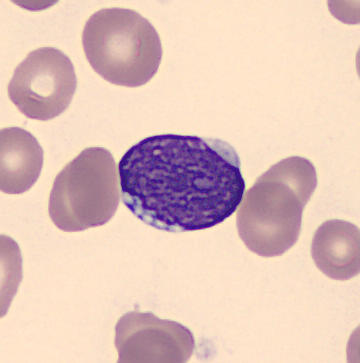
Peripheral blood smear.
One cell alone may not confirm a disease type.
This is a lymphoblast.